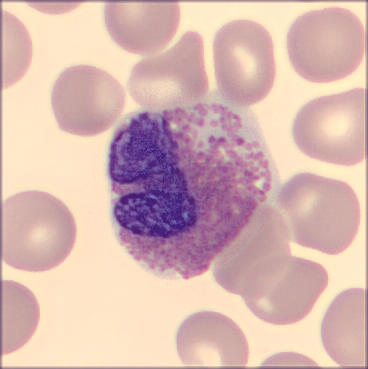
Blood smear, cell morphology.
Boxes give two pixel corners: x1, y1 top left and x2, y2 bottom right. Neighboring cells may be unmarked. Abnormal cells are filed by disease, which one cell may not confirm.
Eosinophil: x1=103 y1=98 x2=275 y2=279